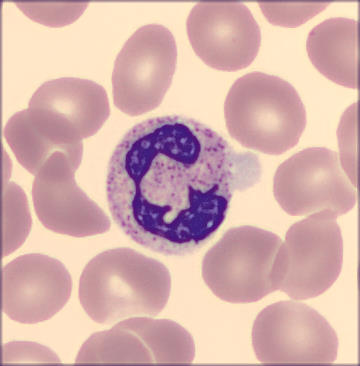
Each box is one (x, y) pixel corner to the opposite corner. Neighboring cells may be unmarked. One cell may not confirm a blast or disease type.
Peripheral blood smear.
(105, 113) to (235, 258): neutrophil